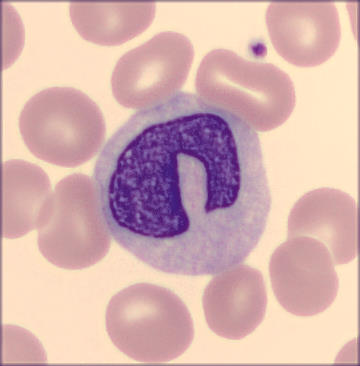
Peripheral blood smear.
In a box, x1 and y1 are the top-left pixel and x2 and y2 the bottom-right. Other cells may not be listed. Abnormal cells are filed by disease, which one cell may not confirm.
Monocyte: x1=92 y1=90 x2=273 y2=278